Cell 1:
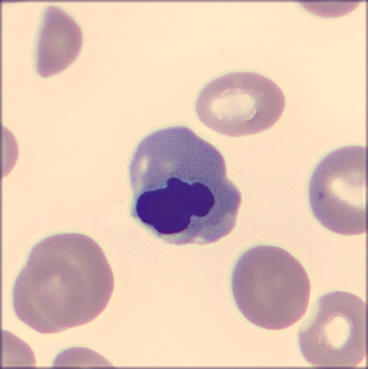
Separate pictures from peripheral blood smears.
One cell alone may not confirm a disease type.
Erythroblast.
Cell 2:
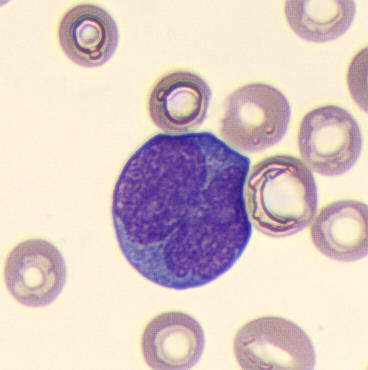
Acute promyelocytic leukemia (AML-M3) cell.